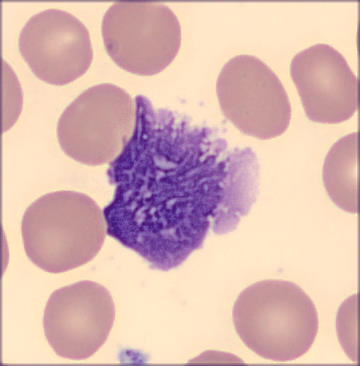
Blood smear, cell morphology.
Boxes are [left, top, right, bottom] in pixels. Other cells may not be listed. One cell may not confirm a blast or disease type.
[99, 104, 257, 272]: lysed cell